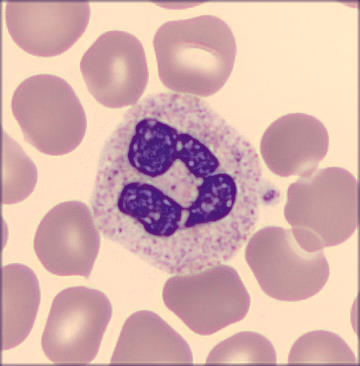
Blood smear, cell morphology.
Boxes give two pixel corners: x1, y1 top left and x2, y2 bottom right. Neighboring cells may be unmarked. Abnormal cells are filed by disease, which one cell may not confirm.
Neutrophil: x1=91 y1=88 x2=261 y2=278